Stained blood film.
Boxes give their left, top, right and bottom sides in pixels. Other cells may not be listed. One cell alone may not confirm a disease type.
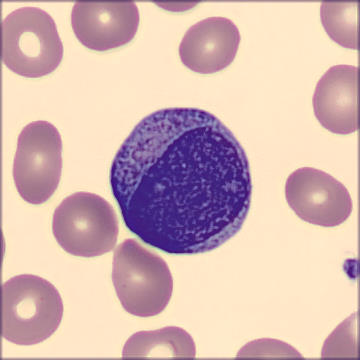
Acute promyelocytic leukemia (AML-M3) cell: left=108, top=105, right=255, bottom=256